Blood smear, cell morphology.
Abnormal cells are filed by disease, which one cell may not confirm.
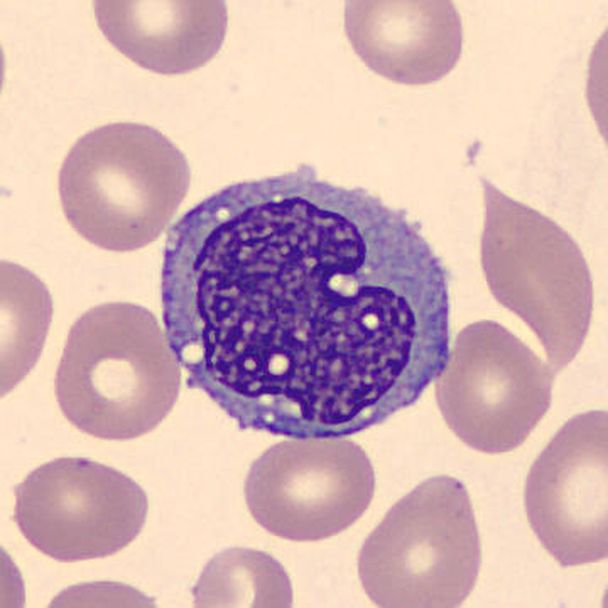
Monoblast.